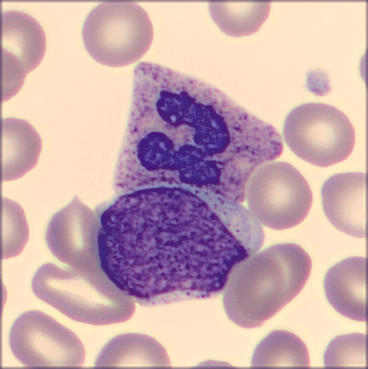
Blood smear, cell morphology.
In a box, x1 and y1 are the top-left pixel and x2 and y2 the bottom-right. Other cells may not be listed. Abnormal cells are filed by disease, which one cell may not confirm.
Myeloblast: x1=88 y1=185 x2=264 y2=305
Neutrophil: x1=103 y1=58 x2=297 y2=176